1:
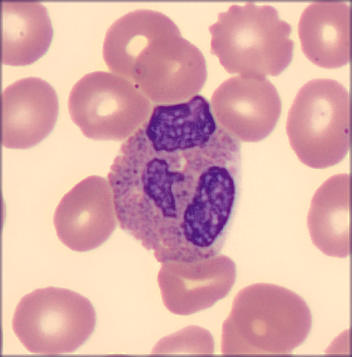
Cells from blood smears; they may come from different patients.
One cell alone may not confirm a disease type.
Eosinophil.
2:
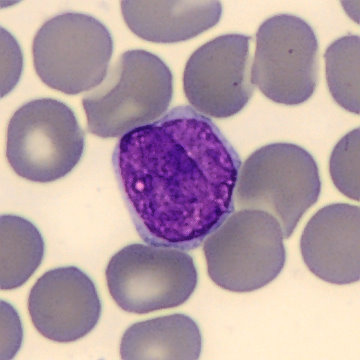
Follicular lymphoma cell.
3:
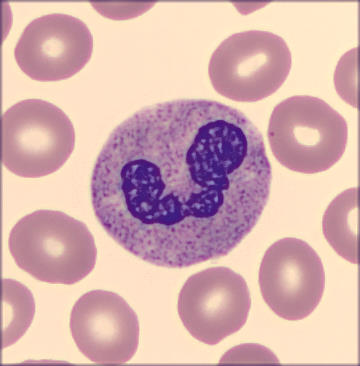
Neutrophil.
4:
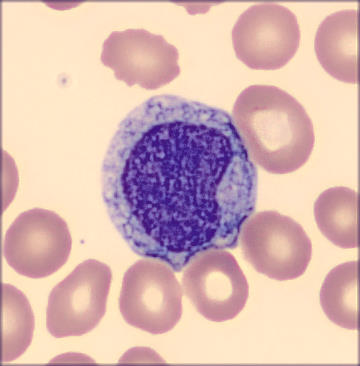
Myelocyte.
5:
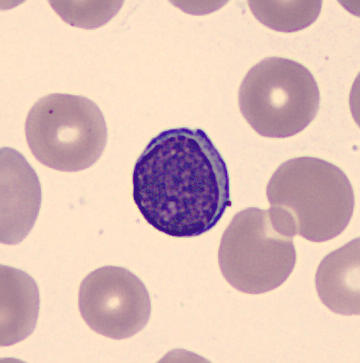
Chronic lymphocytic leukemia cell.
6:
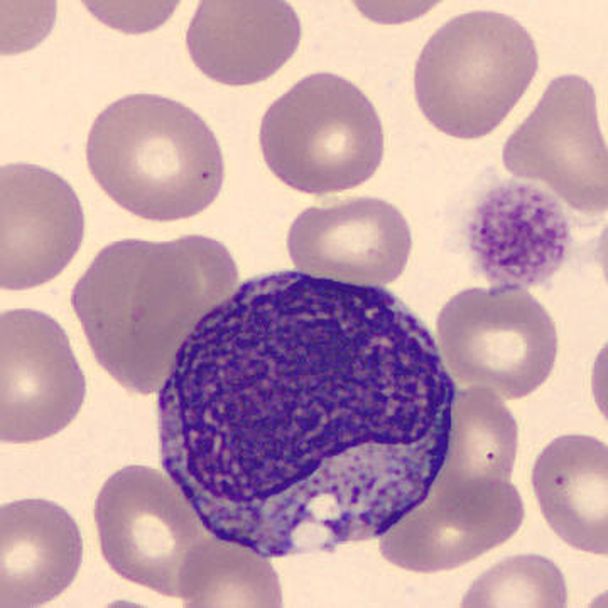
Promyelocyte.